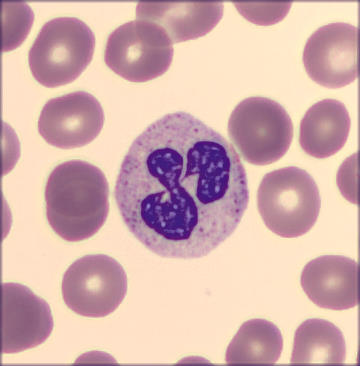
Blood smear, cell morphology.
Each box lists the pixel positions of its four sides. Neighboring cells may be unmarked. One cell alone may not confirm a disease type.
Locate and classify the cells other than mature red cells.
Neutrophil: left=113, top=110, right=251, bottom=261